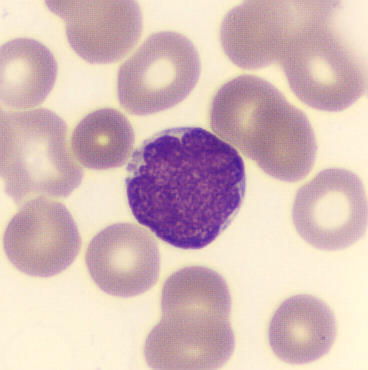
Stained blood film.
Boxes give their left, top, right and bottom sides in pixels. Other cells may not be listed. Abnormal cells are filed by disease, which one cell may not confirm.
Monoblast: left=124, top=123, right=248, bottom=251